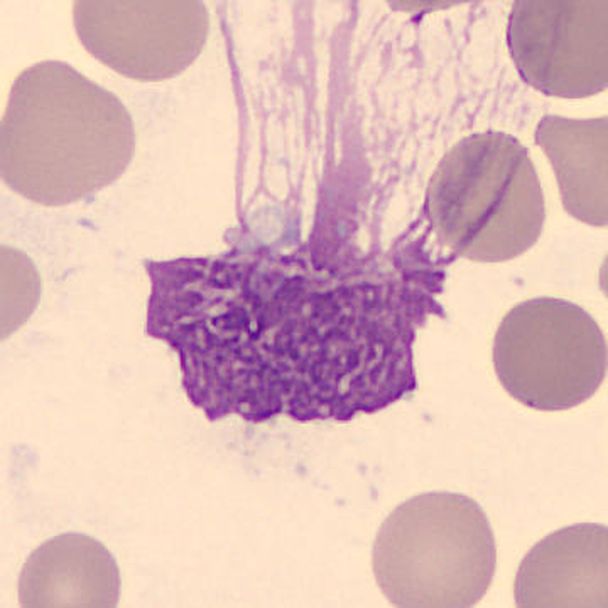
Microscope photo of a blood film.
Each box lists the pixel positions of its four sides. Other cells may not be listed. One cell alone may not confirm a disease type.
Lysed cell: left=142, top=151, right=458, bottom=427